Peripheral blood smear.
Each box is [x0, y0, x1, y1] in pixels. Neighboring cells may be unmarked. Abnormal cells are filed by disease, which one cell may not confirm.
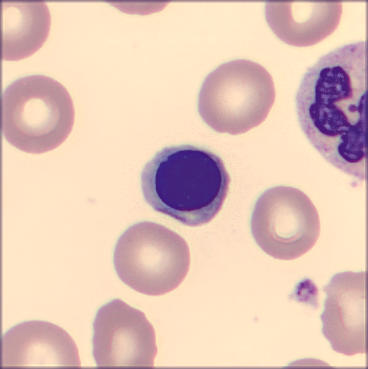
Erythroblast: [138, 143, 231, 226]